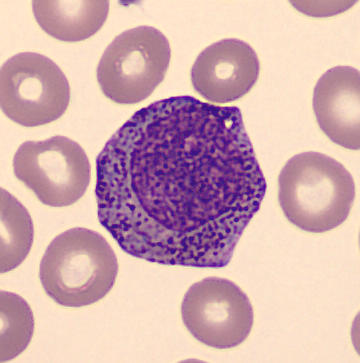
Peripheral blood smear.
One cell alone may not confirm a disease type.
The cell is a promyelocyte.